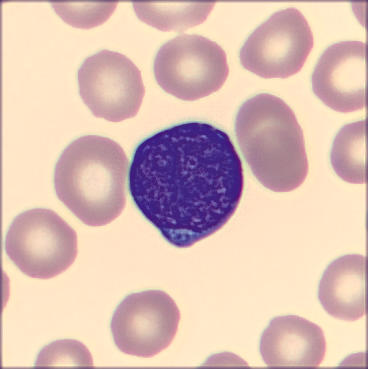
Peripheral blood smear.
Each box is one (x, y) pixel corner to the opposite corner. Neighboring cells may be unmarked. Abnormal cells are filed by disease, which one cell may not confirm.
Lymphoblast: (127, 117) to (243, 248)